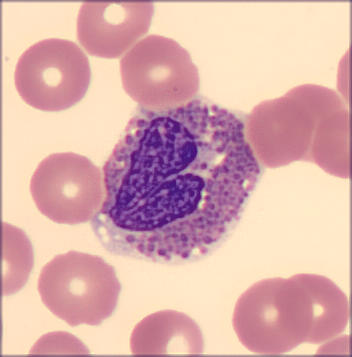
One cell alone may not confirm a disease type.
Microscope photo of a blood film.
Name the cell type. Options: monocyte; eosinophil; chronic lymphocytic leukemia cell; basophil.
This is an eosinophil.